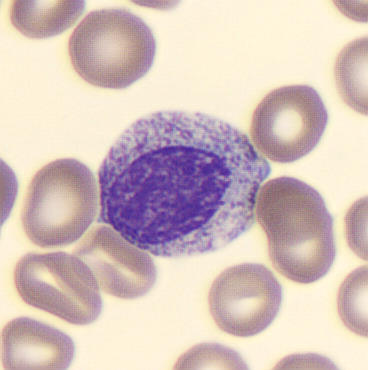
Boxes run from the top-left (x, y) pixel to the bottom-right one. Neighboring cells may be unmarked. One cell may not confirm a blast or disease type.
Stained blood film.
Myelocyte: (93, 103) to (267, 261)